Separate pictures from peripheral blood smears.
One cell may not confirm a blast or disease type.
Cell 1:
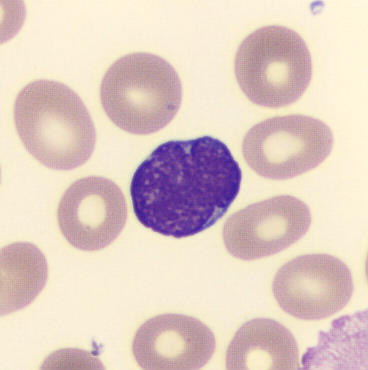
Mantle cell lymphoma cell.
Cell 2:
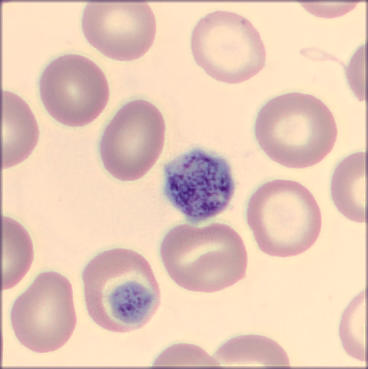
Giant platelet.
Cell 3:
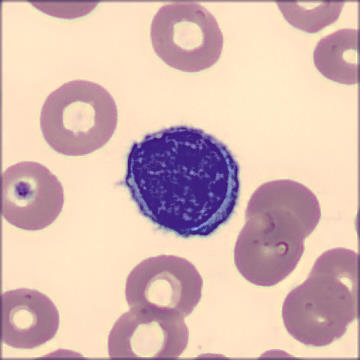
Mantle cell lymphoma cell.
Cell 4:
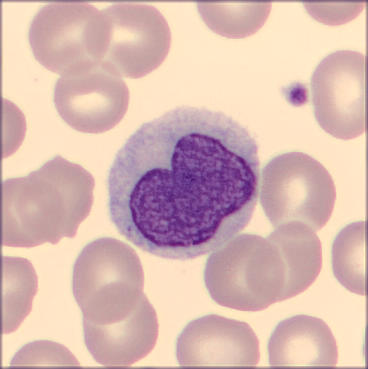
Monocyte.
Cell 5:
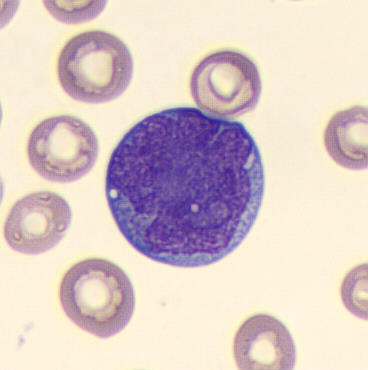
Acute promyelocytic leukemia (AML-M3) cell.
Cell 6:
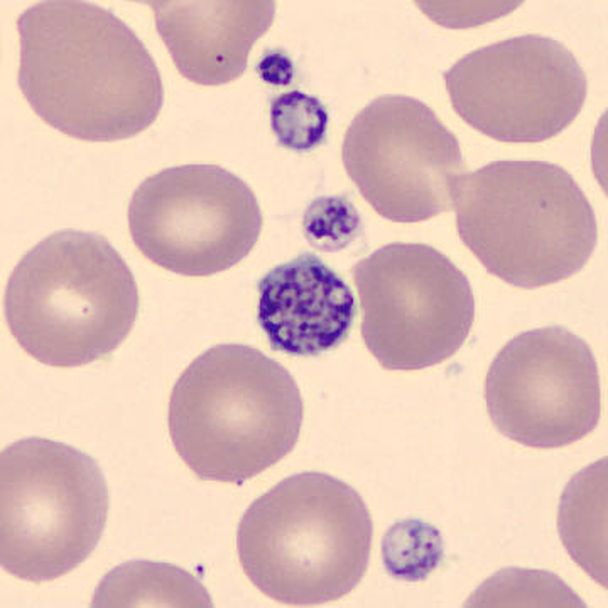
Giant platelet.
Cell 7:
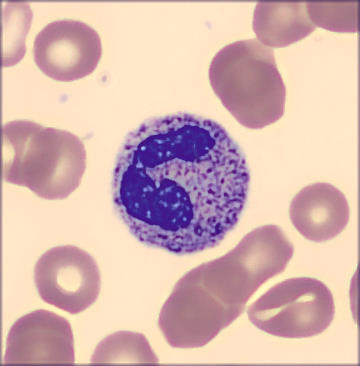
Neutrophil.
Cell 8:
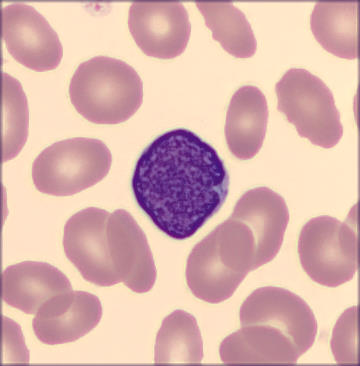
Lymphoblast.